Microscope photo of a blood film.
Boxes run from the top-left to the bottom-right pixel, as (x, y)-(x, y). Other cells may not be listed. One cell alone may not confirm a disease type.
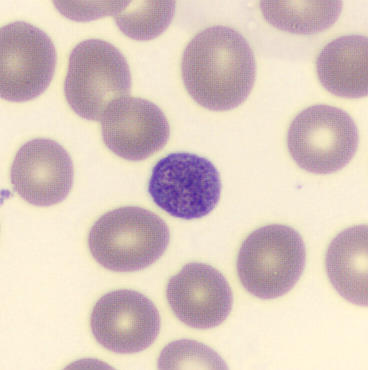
(148, 151)-(222, 220): giant platelet